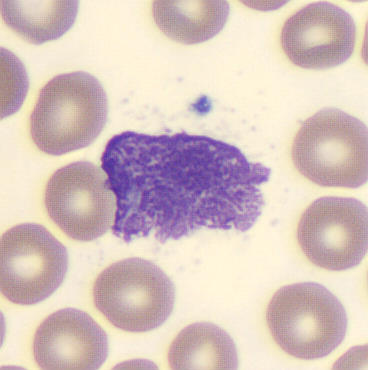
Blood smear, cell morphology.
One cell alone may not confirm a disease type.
Classified as a lysed cell.